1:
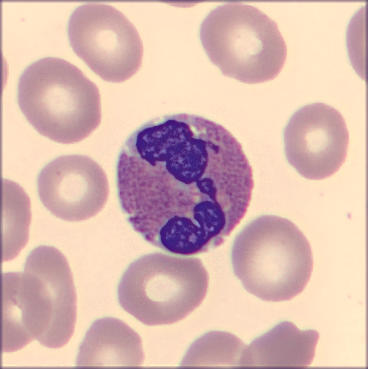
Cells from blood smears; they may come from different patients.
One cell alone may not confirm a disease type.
Eosinophil.
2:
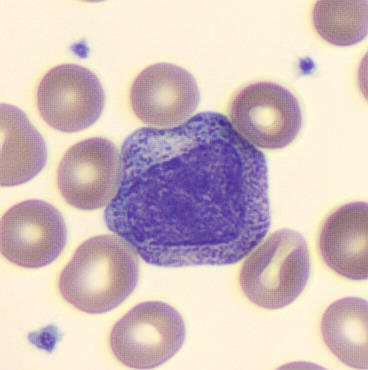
Promyelocyte.
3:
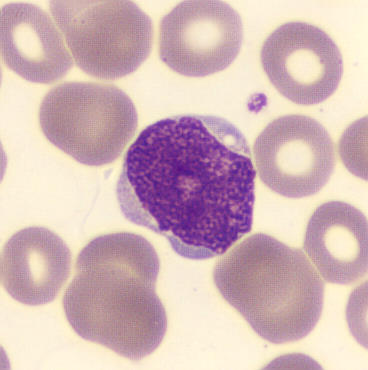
Myeloblast.